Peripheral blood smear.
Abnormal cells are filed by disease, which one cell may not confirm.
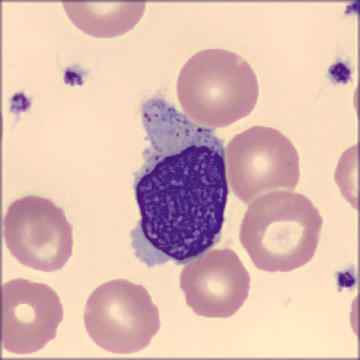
This is a large granular lymphocyte.